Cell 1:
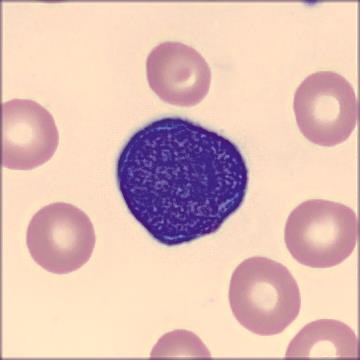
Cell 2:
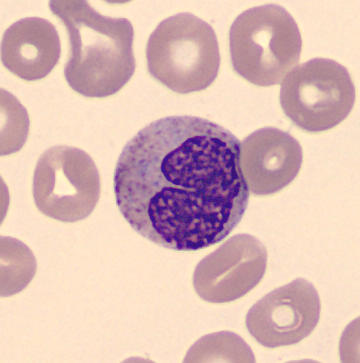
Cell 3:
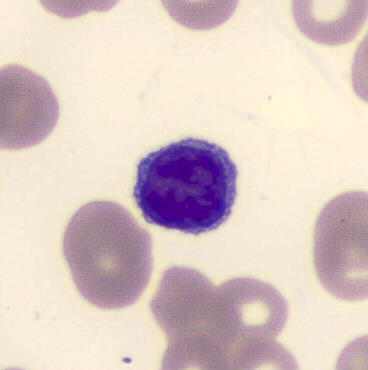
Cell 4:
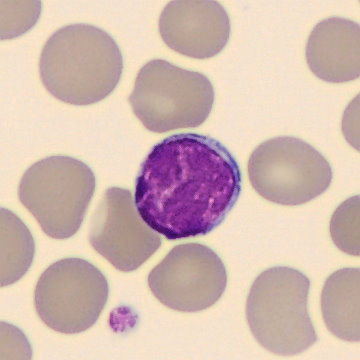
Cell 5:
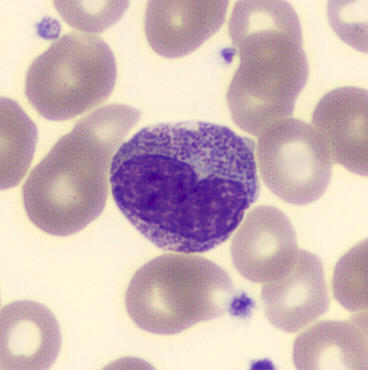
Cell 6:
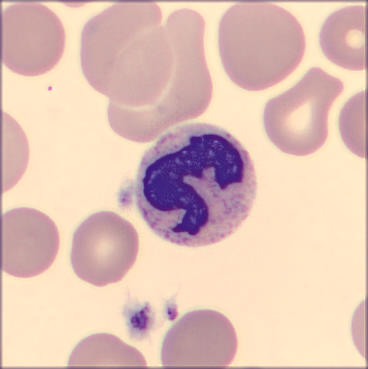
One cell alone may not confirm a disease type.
Cells from blood smears; they may come from different patients.
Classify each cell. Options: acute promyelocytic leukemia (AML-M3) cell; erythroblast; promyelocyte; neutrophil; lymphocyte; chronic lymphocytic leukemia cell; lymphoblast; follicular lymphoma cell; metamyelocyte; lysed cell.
Cell 1: acute promyelocytic leukemia (AML-M3) cell
Cell 2: metamyelocyte
Cell 3: lymphocyte
Cell 4: chronic lymphocytic leukemia cell
Cell 5: metamyelocyte
Cell 6: neutrophil